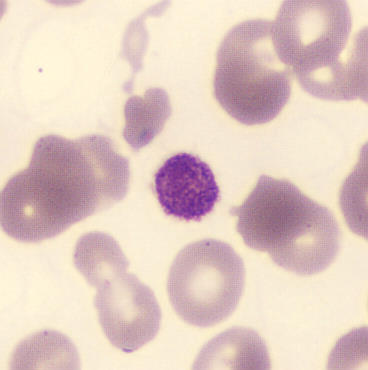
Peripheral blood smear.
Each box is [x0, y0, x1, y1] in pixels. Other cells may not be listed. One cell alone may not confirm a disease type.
[152, 151, 221, 222]: giant platelet